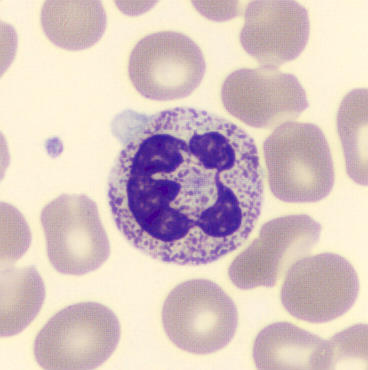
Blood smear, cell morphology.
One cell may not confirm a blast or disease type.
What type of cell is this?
Neutrophil.